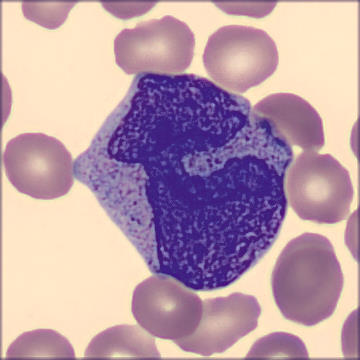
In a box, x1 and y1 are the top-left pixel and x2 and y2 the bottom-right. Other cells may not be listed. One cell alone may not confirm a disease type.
Microscope photo of a blood film.
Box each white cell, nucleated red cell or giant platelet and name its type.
Acute promyelocytic leukemia (AML-M3) cell: x1=78 y1=67 x2=289 y2=293